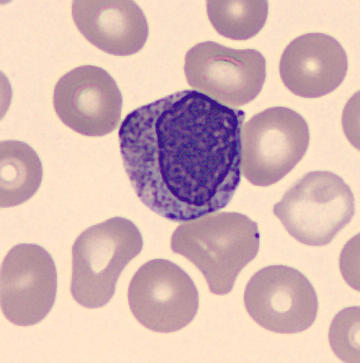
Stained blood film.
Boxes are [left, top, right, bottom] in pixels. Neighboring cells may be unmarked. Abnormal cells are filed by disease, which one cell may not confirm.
Myelocyte: [117, 86, 242, 223]